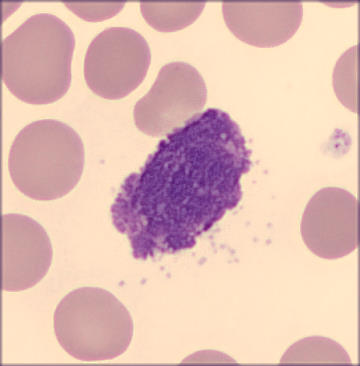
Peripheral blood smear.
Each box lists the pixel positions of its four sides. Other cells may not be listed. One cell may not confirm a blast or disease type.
left=110, top=108, right=250, bottom=262: lysed cell